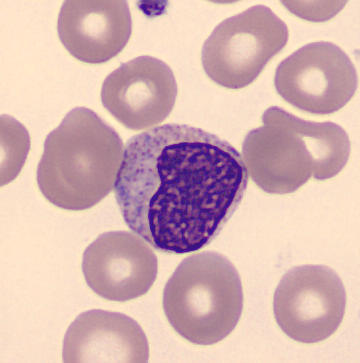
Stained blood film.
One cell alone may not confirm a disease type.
Metamyelocyte.